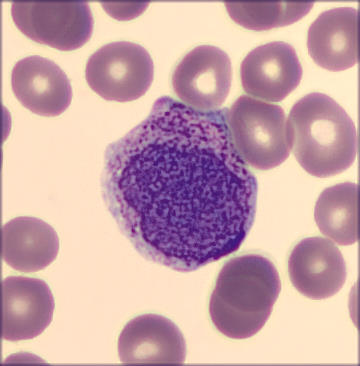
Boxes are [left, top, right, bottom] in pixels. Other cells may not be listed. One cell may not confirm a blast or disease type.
Stained blood film.
[99, 97, 259, 273]: myelocyte